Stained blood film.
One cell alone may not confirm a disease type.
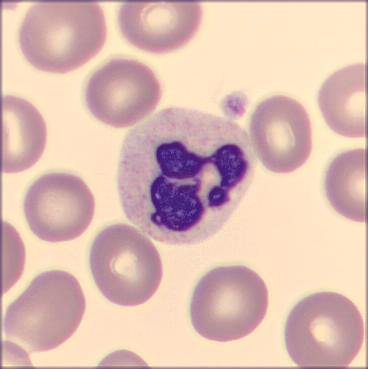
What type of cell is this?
Neutrophil.